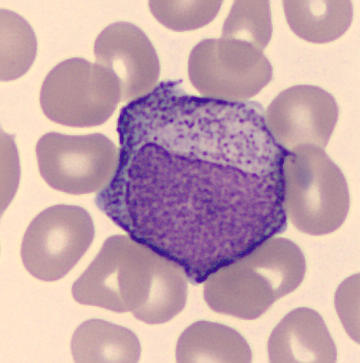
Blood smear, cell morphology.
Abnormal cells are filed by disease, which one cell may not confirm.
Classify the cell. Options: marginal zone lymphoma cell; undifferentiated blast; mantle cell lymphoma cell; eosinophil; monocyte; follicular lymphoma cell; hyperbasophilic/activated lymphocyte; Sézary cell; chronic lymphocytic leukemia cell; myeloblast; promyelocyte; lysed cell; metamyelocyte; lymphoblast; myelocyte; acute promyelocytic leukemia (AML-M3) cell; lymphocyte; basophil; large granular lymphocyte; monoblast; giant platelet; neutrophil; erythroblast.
Promyelocyte.